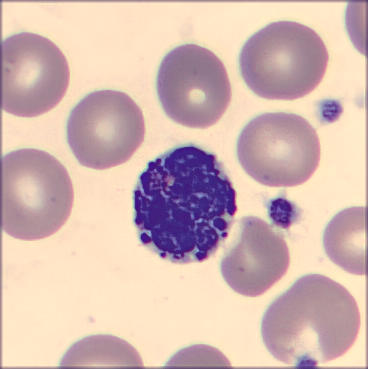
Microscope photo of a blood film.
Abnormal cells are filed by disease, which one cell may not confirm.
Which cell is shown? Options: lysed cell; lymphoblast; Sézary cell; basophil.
Basophil.